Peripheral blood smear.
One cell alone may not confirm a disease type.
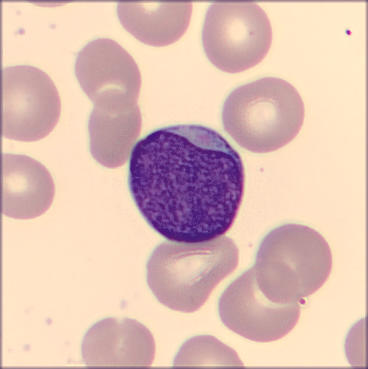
Cell type: undifferentiated blast.